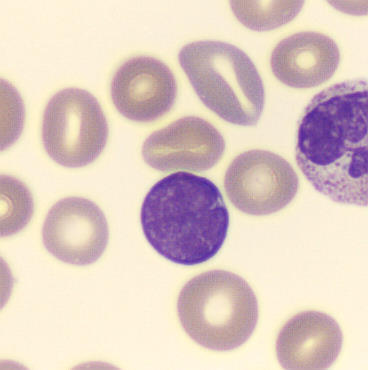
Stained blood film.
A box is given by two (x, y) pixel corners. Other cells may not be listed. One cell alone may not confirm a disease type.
(137, 170)-(231, 268): follicular lymphoma cell